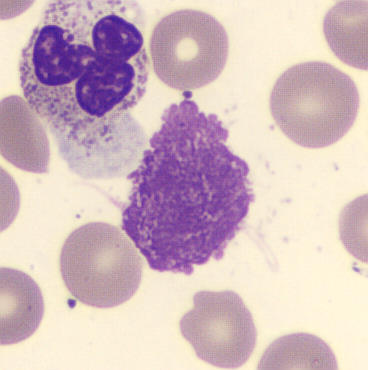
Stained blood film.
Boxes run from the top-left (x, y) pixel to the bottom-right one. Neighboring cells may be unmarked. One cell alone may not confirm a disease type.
(120, 101) to (256, 275): lysed cell